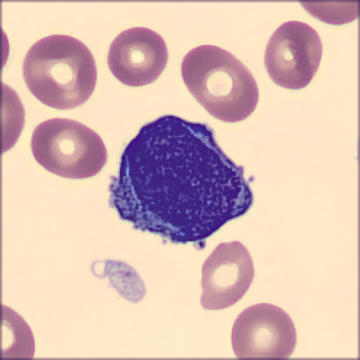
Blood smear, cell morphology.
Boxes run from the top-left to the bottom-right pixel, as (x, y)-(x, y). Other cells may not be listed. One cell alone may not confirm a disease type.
(106, 114)-(254, 247): acute promyelocytic leukemia (AML-M3) cell